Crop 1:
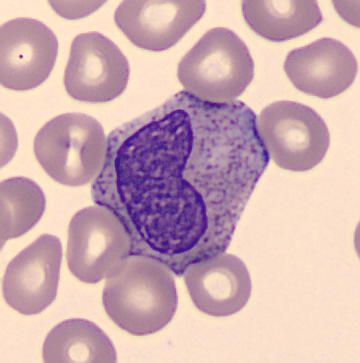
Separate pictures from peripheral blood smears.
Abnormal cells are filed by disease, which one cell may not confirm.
Metamyelocyte.
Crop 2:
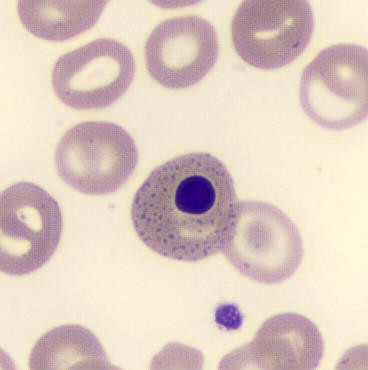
Erythroblast.
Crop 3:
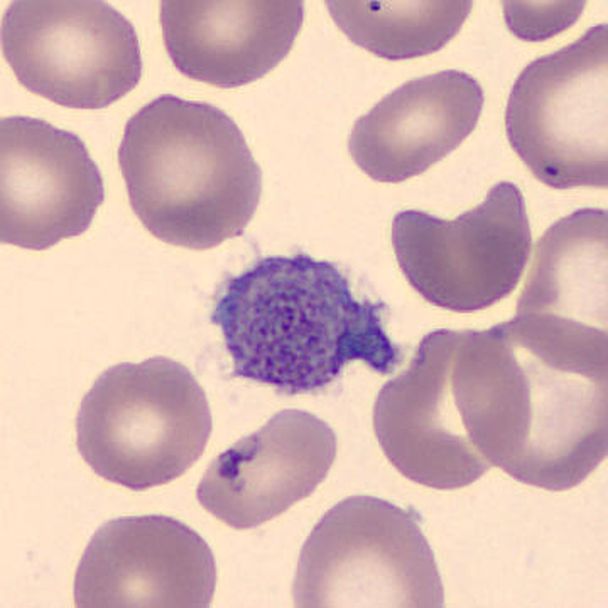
Giant platelet.
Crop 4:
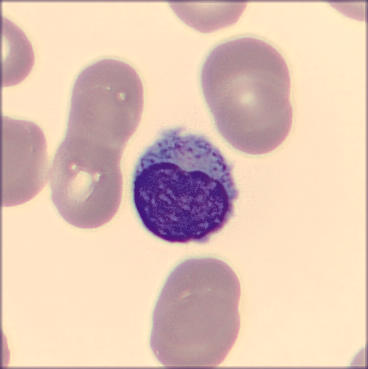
Large granular lymphocyte.